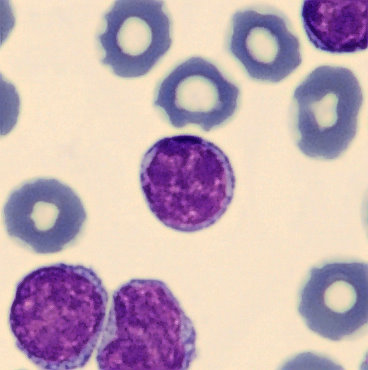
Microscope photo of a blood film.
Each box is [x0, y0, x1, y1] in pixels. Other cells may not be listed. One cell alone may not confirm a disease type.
[95, 275, 200, 369]: chronic lymphocytic leukemia cell
[137, 132, 238, 232]: chronic lymphocytic leukemia cell
[297, 1, 368, 53]: chronic lymphocytic leukemia cell
3 cells are marked: chronic lymphocytic leukemia cell (3).